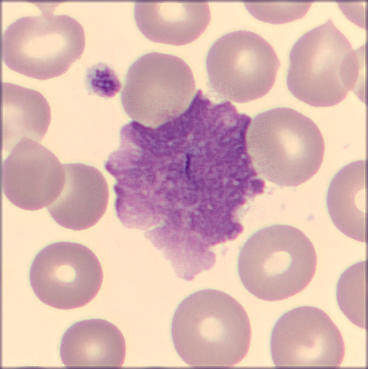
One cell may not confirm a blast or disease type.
Stained blood film.
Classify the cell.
This is a lysed cell.